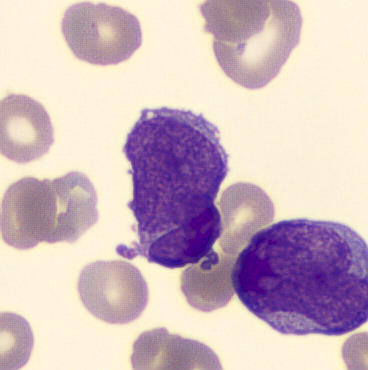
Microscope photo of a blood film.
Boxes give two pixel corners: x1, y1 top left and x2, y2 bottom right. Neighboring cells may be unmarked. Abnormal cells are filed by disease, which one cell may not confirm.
Acute promyelocytic leukemia (AML-M3) cell: x1=123 y1=105 x2=230 y2=268
Acute promyelocytic leukemia (AML-M3) cell: x1=231 y1=214 x2=368 y2=339